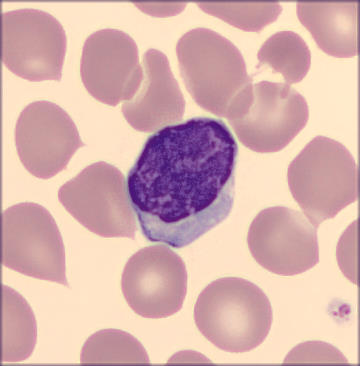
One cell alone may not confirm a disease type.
Peripheral blood smear.
The cell is a chronic lymphocytic leukemia cell.